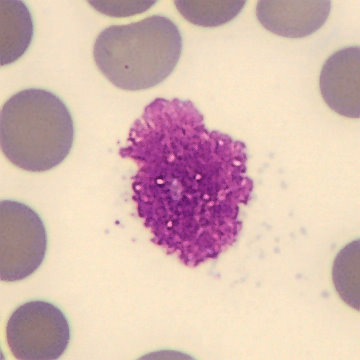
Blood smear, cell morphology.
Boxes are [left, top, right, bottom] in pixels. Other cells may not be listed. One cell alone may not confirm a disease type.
[121, 96, 255, 269]: lysed cell